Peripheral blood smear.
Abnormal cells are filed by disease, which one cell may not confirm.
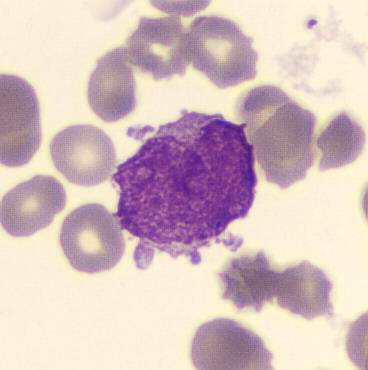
Acute promyelocytic leukemia (AML-M3) cell.